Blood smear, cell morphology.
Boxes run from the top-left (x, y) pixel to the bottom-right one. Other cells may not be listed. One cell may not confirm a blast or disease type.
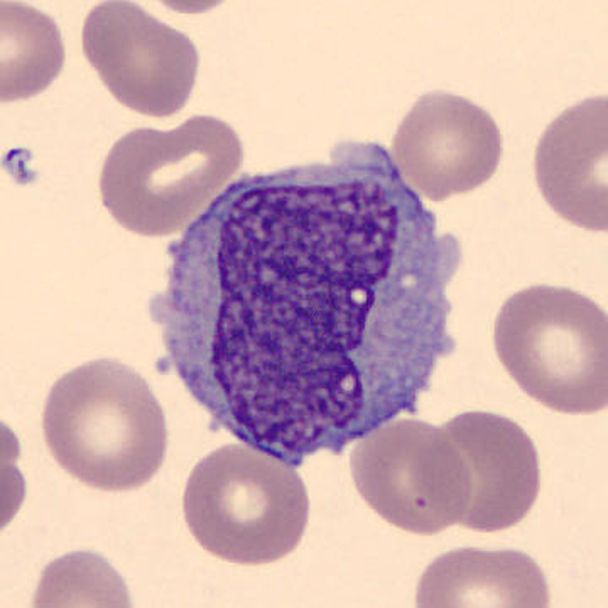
(156, 143) to (455, 467): monoblast